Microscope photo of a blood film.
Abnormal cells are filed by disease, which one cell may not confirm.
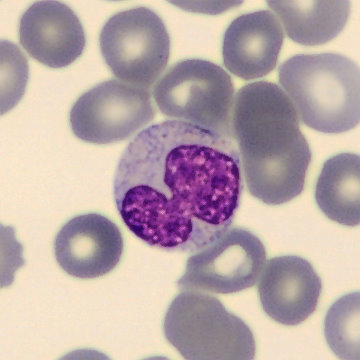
Classified as a neutrophil.